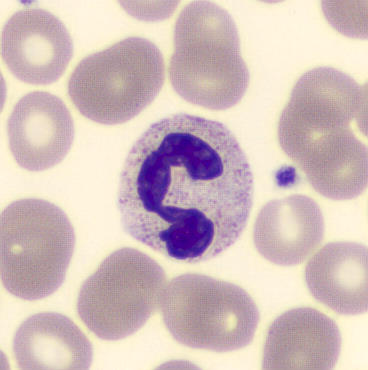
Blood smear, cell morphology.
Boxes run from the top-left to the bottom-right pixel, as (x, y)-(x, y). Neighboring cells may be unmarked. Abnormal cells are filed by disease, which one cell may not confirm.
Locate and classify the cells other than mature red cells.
Neutrophil: (115, 111)-(256, 263)